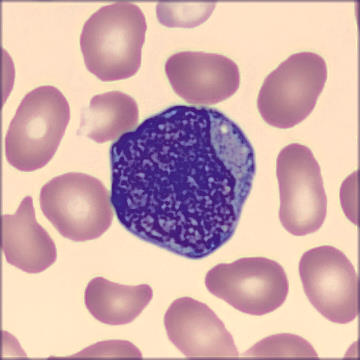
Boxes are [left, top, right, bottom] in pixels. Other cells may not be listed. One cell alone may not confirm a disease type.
Peripheral blood smear.
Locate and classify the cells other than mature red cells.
Undifferentiated blast: [108, 103, 258, 261]